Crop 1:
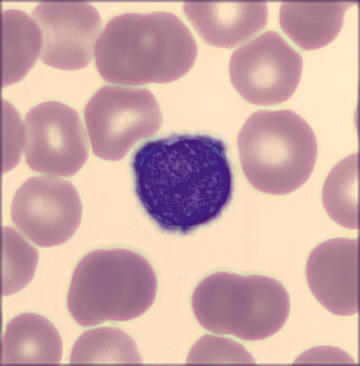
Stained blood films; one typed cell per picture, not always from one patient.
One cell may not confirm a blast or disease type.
Lymphocyte.
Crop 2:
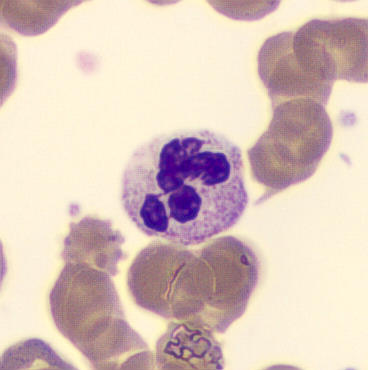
Neutrophil.
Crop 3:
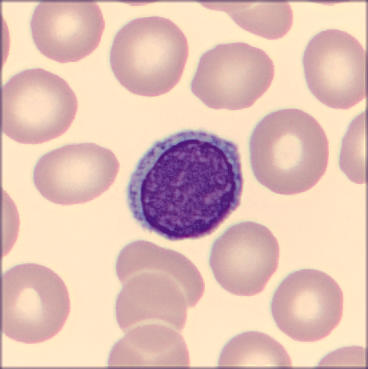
Lymphocyte.